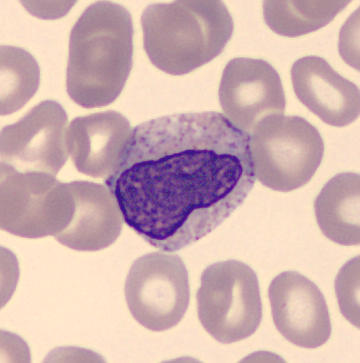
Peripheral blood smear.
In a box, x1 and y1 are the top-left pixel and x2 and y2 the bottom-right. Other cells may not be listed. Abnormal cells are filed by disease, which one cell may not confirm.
Metamyelocyte: x1=107 y1=107 x2=257 y2=252